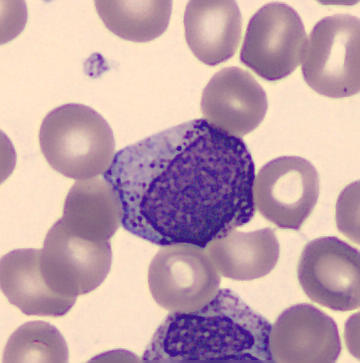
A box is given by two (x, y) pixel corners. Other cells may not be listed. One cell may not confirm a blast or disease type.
Blood smear, cell morphology.
Myelocyte: (103, 117)-(258, 251)